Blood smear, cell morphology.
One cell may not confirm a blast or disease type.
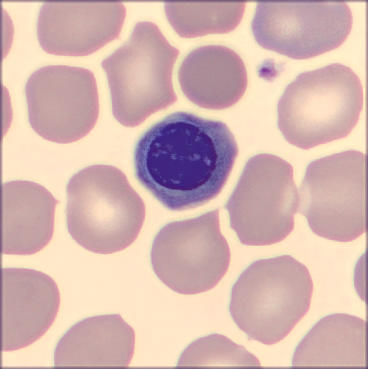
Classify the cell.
This is an erythroblast.